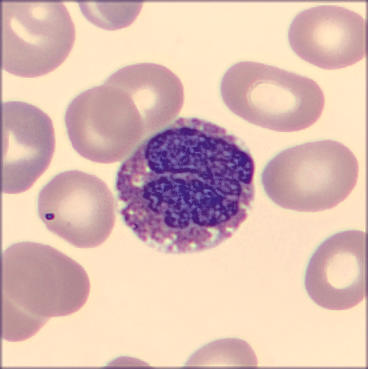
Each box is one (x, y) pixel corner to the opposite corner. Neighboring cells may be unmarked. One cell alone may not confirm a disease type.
Stained blood film.
Eosinophil: (114, 116) to (257, 258)